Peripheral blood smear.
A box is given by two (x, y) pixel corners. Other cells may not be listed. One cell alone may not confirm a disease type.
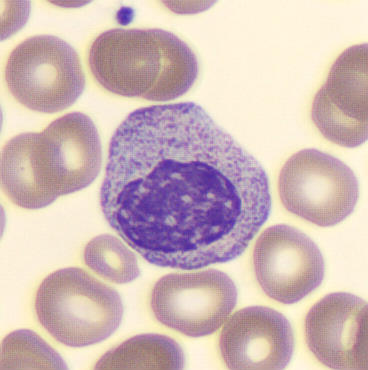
Myelocyte: (95, 99)-(275, 273)